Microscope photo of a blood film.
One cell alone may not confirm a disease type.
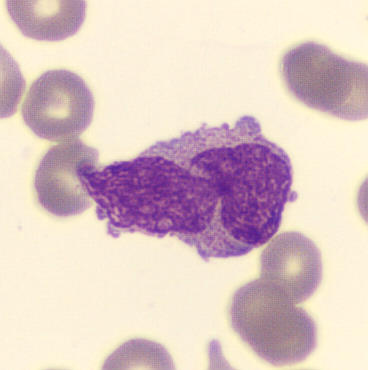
Acute promyelocytic leukemia (AML-M3) cell.